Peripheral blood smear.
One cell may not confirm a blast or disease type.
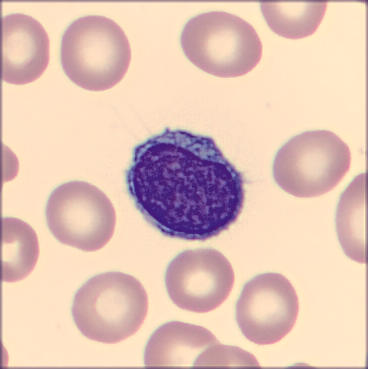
The cell is a lymphocyte.